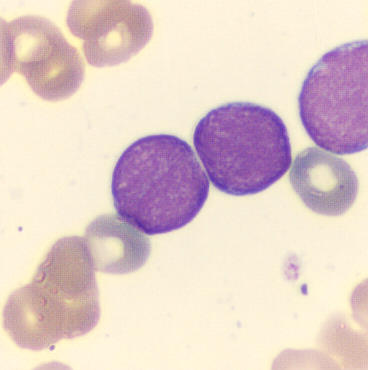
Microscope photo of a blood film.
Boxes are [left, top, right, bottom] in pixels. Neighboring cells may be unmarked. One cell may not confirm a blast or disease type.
Lymphoblast: [110, 130, 208, 234]
Lymphoblast: [192, 98, 293, 198]
Lymphoblast: [296, 35, 367, 156]
3 cells are marked: lymphoblast (3).